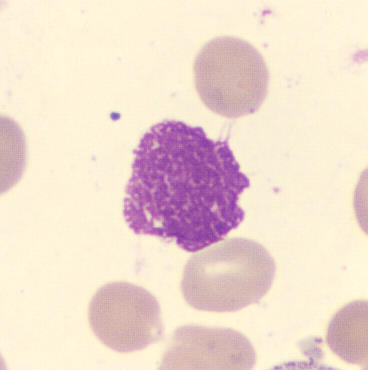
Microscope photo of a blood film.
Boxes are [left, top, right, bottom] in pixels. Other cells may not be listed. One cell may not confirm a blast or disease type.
Lysed cell: [122, 117, 250, 253]